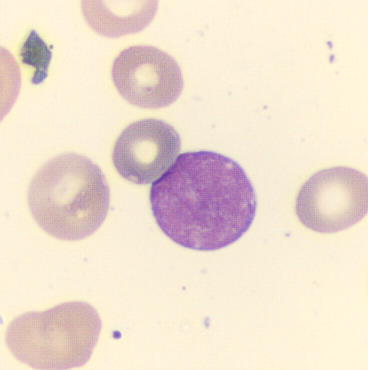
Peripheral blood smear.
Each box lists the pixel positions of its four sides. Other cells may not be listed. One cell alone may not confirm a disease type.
left=149, top=145, right=259, bottom=253: lymphoblast